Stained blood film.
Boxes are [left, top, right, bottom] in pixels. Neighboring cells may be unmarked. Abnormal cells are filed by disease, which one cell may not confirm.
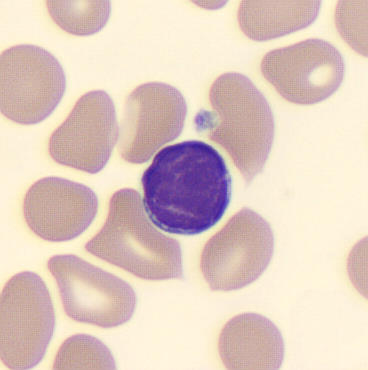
[141, 138, 233, 237]: chronic lymphocytic leukemia cell